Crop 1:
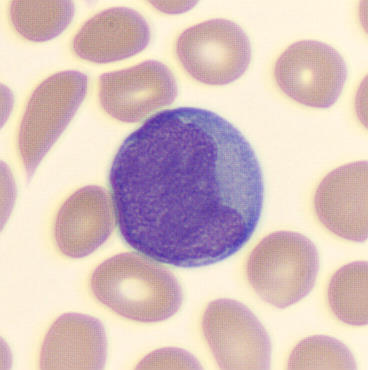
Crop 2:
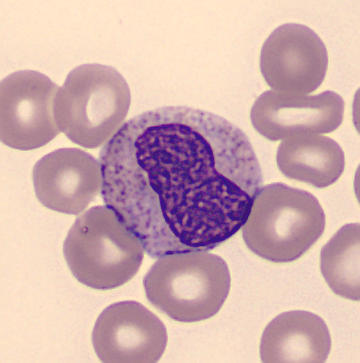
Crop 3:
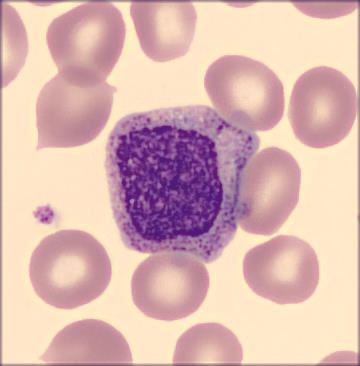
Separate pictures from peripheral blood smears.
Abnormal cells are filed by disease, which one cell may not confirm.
Crop 1: myeloblast
Crop 2: metamyelocyte
Crop 3: myelocyte